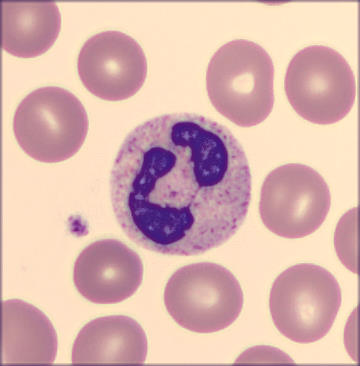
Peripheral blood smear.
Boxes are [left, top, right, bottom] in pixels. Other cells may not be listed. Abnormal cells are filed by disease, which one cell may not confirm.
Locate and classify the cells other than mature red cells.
Neutrophil: [109, 111, 252, 258]